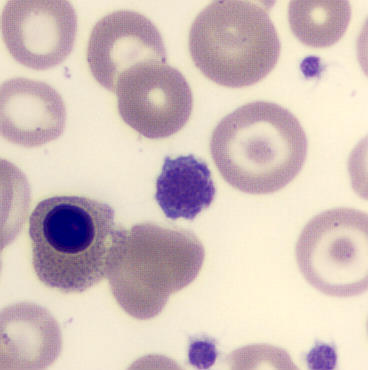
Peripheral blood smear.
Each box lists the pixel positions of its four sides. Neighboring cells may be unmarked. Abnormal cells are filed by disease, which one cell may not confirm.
Giant platelet: left=153, top=154, right=216, bottom=221